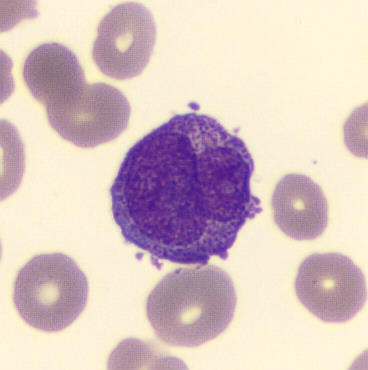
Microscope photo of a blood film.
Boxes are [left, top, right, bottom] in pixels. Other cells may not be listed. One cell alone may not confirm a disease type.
Acute promyelocytic leukemia (AML-M3) cell: [107, 110, 260, 267]